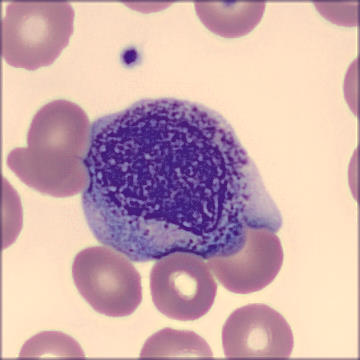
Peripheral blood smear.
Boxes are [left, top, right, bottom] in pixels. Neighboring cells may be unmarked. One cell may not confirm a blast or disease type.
Promyelocyte: [79, 97, 276, 266]